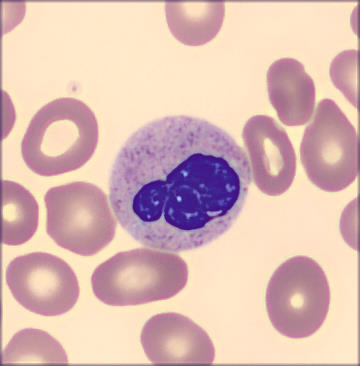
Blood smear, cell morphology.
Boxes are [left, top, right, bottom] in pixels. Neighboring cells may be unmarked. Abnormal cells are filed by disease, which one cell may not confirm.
Neutrophil: [105, 115, 252, 257]